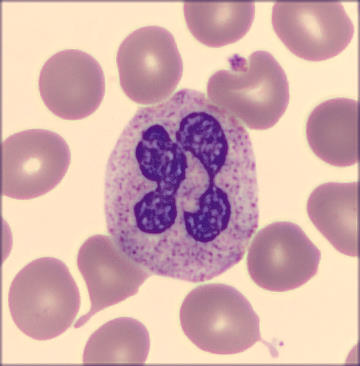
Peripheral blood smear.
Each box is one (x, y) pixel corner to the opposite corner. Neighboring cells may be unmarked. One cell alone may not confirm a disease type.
Neutrophil: (101, 88) to (259, 281)